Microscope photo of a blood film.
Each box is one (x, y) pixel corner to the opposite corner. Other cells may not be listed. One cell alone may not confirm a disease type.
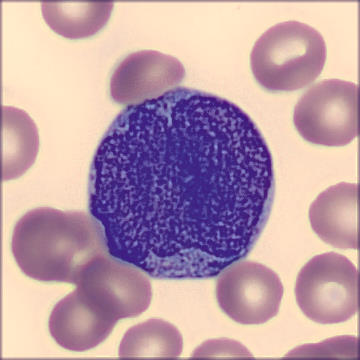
Acute promyelocytic leukemia (AML-M3) cell: (86, 84) to (275, 282)